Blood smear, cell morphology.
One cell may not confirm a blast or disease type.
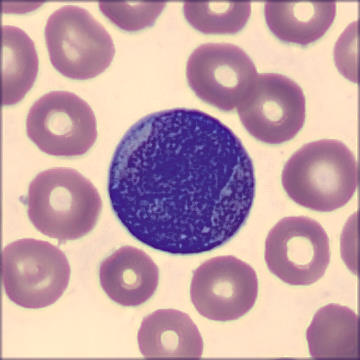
Acute promyelocytic leukemia (AML-M3) cell.